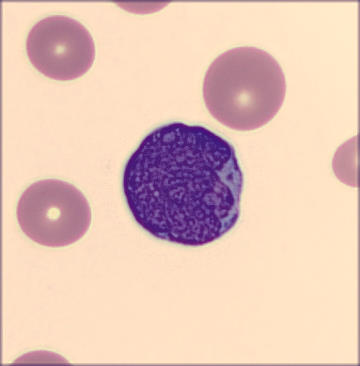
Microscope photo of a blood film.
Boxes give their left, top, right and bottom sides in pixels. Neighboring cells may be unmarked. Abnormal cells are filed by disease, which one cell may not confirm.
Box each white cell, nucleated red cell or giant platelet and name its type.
Lymphoblast: left=120, top=119, right=245, bottom=247